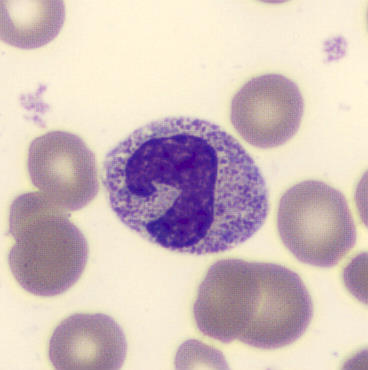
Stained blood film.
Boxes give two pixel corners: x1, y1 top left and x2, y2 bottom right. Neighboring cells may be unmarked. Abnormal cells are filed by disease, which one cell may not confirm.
x1=100 y1=112 x2=271 y2=259: neutrophil